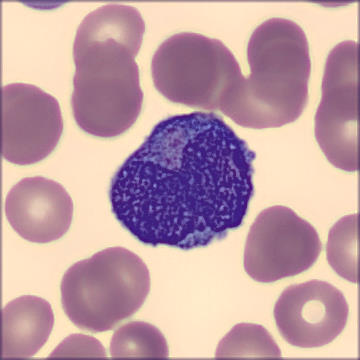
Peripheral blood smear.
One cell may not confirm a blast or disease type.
Acute promyelocytic leukemia (AML-M3) cell.